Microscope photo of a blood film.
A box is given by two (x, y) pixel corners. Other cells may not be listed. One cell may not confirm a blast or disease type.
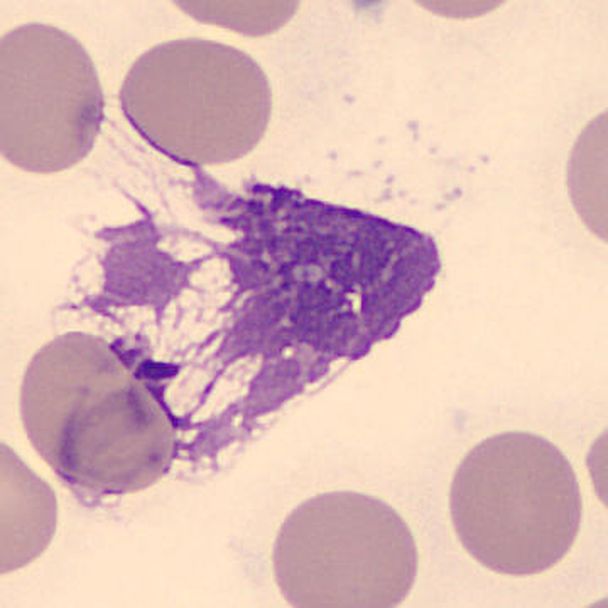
Lysed cell: (25, 177)-(450, 495)